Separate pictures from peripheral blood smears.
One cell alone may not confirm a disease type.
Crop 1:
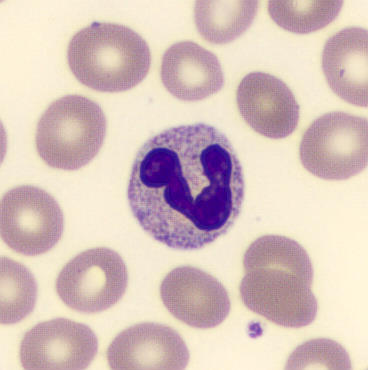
Neutrophil.
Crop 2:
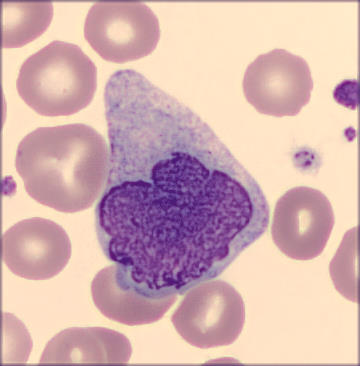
Monocyte.
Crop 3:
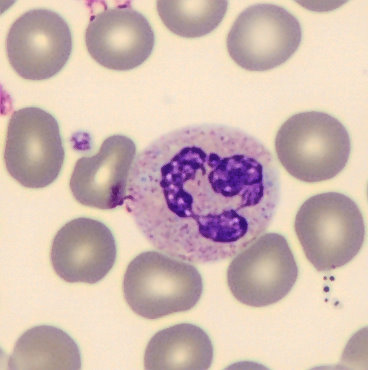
Neutrophil.
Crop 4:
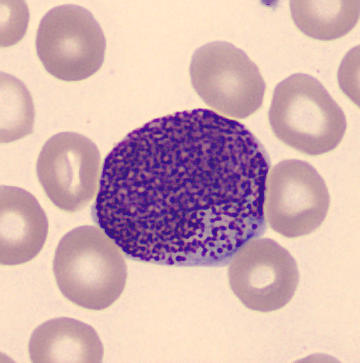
Promyelocyte.
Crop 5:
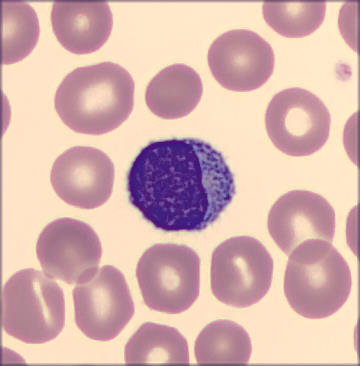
Lymphocyte.
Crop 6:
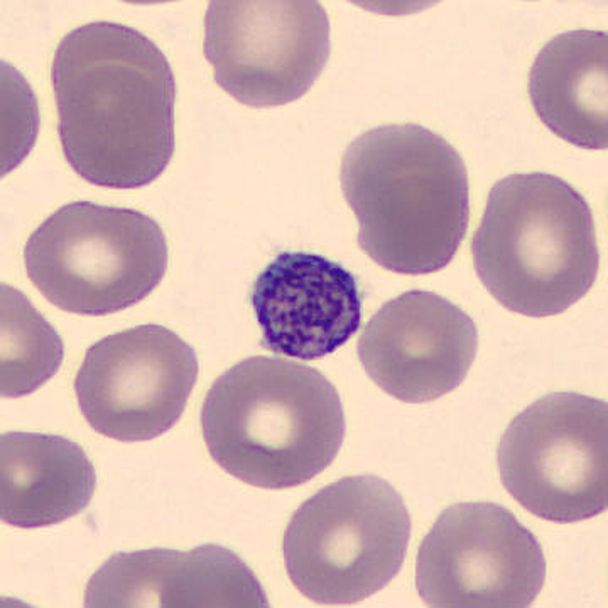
Giant platelet.
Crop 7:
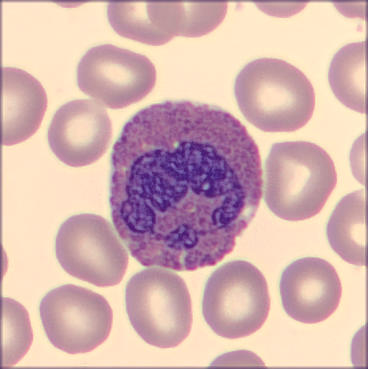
Eosinophil.
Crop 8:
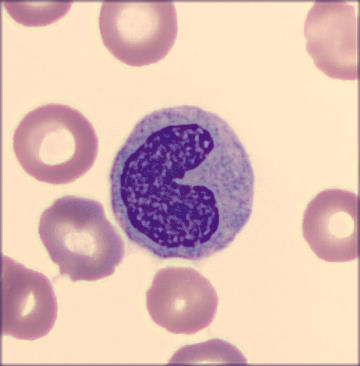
Monocyte.